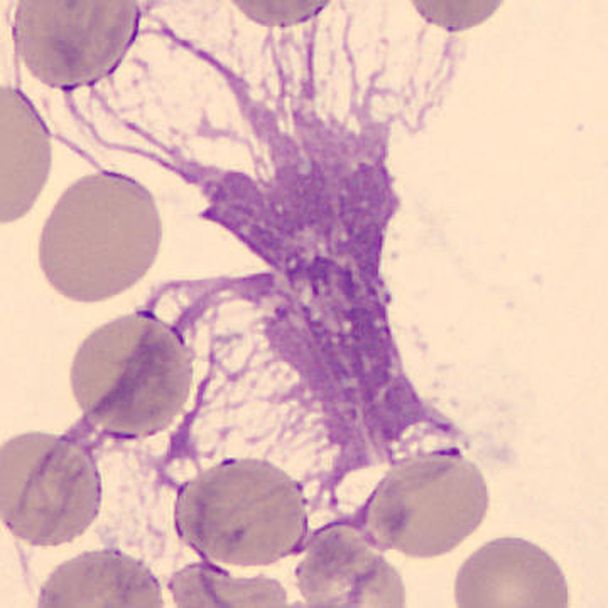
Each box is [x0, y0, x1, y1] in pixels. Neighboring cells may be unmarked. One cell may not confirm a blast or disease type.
Microscope photo of a blood film.
Lysed cell: [174, 89, 442, 381]